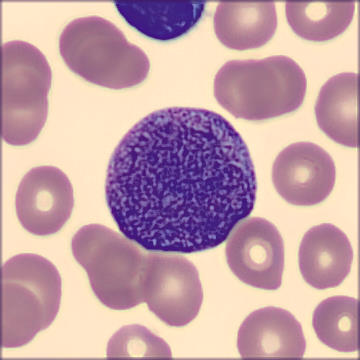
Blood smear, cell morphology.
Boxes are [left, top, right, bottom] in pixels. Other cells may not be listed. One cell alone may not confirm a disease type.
[104, 104, 258, 253]: acute promyelocytic leukemia (AML-M3) cell